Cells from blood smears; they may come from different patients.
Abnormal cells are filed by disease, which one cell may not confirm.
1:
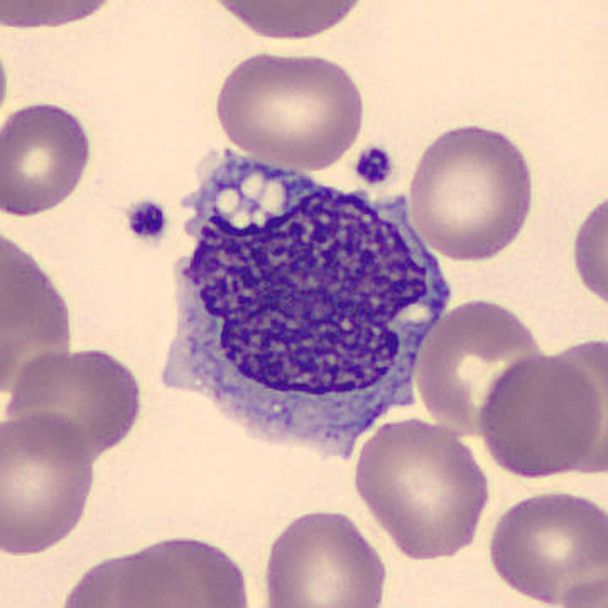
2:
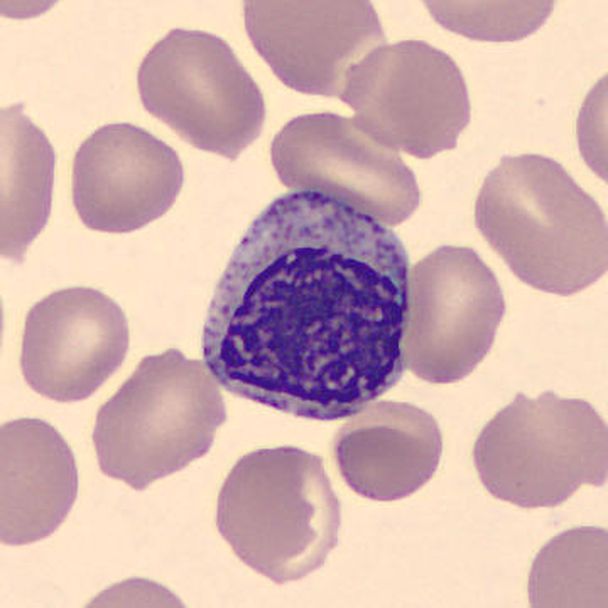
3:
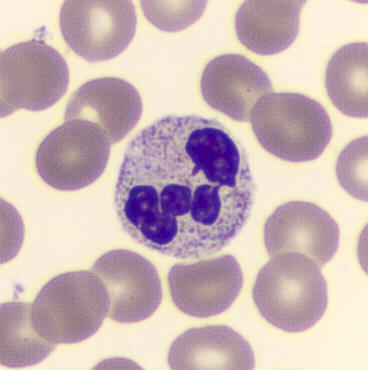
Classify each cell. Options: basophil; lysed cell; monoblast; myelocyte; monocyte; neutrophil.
1: monocyte
2: myelocyte
3: neutrophil